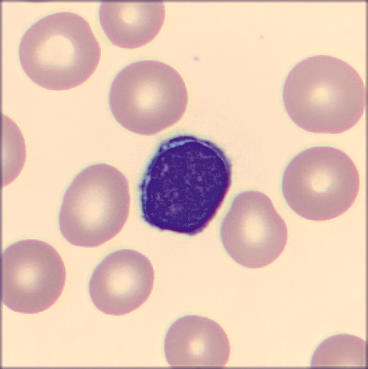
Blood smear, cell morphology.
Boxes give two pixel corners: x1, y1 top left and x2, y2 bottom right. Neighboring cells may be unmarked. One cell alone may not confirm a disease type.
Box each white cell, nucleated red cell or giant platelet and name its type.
Chronic lymphocytic leukemia cell: x1=136 y1=132 x2=232 y2=236